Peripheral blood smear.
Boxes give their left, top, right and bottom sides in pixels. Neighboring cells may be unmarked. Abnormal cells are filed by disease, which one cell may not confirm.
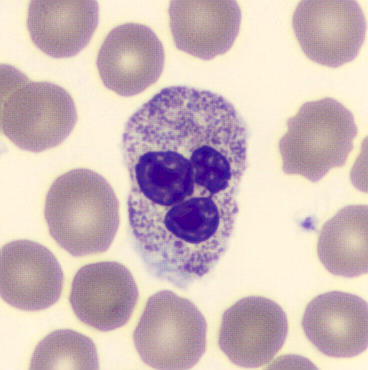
Neutrophil: left=120, top=82, right=250, bottom=292